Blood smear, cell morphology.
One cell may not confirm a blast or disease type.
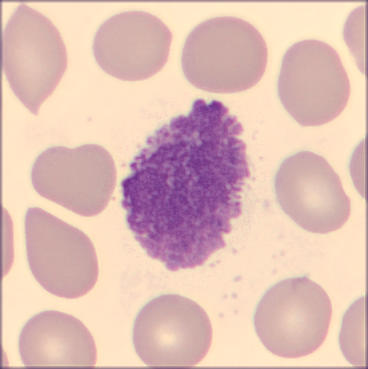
Cell type: lysed cell.